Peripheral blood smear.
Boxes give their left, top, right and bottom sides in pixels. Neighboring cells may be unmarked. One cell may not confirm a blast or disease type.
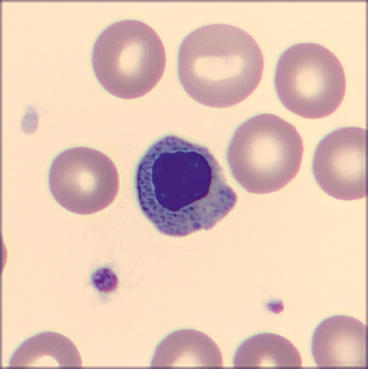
Erythroblast: left=132, top=134, right=233, bottom=237